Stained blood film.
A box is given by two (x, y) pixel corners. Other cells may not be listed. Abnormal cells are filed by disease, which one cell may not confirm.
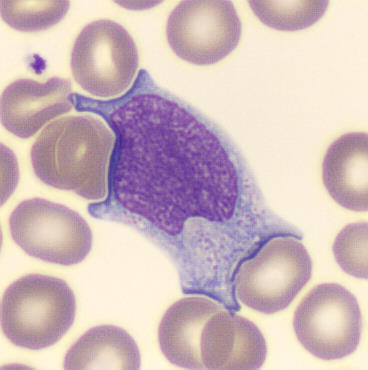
Hyperbasophilic/activated lymphocyte: (90, 71)-(295, 311)